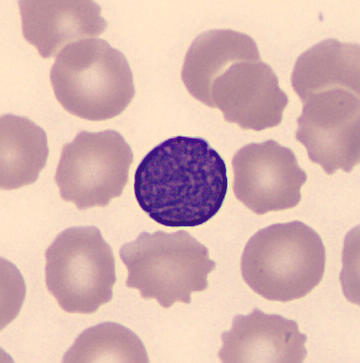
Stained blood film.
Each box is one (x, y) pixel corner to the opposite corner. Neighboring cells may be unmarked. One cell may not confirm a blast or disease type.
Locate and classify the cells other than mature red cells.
Follicular lymphoma cell: (132, 132) to (227, 228)